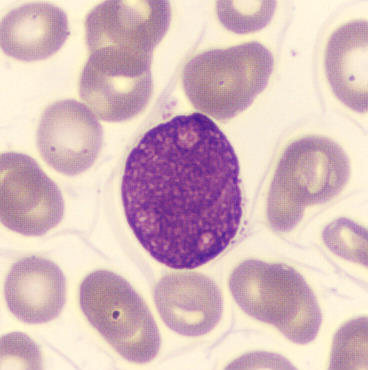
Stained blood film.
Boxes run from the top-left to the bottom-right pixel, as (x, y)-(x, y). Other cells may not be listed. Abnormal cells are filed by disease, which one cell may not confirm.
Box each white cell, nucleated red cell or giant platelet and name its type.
Lymphoblast: (114, 102)-(249, 272)